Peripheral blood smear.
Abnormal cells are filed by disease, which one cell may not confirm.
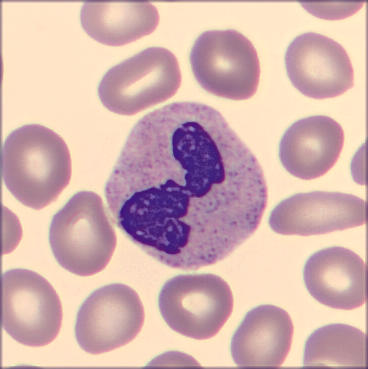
Neutrophil.